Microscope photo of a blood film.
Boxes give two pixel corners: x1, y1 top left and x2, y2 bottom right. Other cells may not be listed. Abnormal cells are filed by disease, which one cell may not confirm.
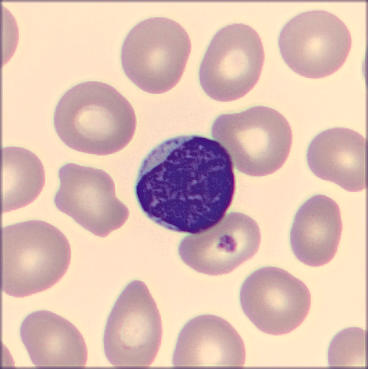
Chronic lymphocytic leukemia cell: x1=134 y1=133 x2=235 y2=234